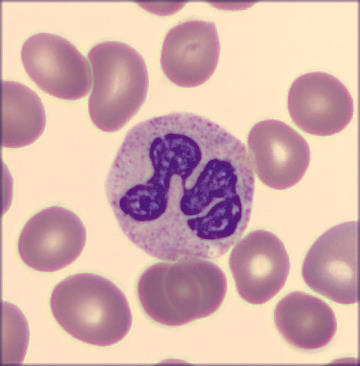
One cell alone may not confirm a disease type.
Stained blood film.
Cell type: neutrophil.